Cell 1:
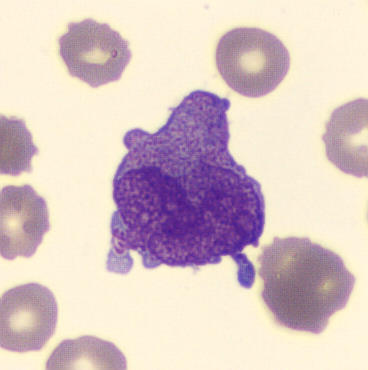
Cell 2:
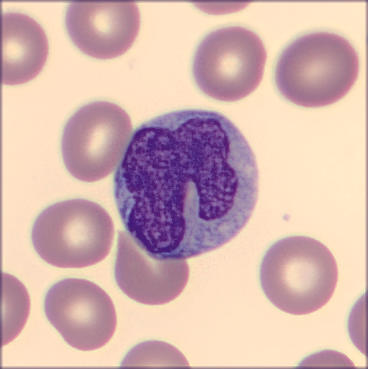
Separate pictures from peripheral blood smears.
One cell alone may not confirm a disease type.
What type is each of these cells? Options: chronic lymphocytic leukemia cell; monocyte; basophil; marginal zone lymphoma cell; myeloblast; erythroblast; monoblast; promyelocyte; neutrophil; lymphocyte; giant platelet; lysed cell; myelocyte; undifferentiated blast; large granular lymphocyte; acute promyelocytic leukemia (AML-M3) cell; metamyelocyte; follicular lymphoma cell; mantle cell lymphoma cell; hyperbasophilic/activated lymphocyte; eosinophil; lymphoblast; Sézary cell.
Cell 1: acute promyelocytic leukemia (AML-M3) cell
Cell 2: monocyte